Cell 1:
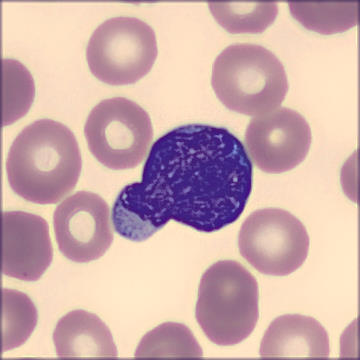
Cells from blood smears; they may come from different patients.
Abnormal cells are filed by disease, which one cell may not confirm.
Undifferentiated blast.
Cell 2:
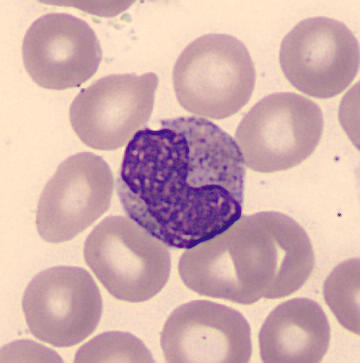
Metamyelocyte.
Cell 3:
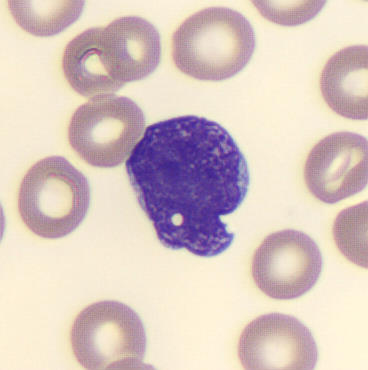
Lymphoblast.
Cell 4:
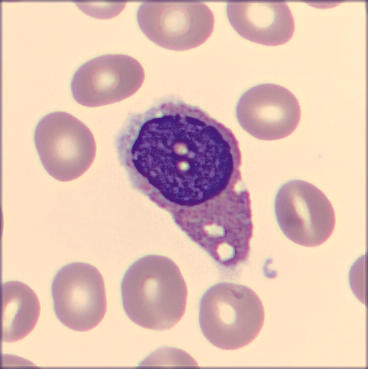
Eosinophil.